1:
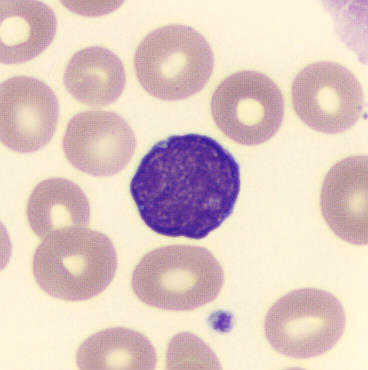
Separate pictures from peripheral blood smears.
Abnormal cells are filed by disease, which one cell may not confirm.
Mantle cell lymphoma cell.
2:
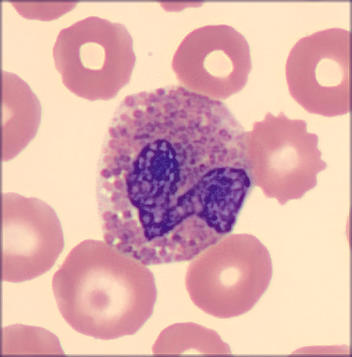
Eosinophil.